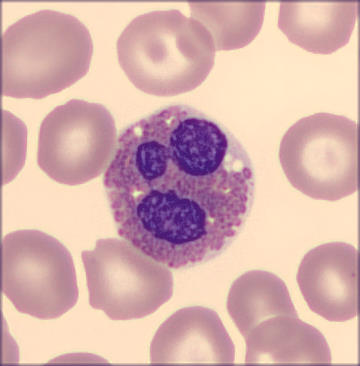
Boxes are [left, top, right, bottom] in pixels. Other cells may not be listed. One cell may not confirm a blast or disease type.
Stained blood film.
[100, 103, 254, 269]: eosinophil